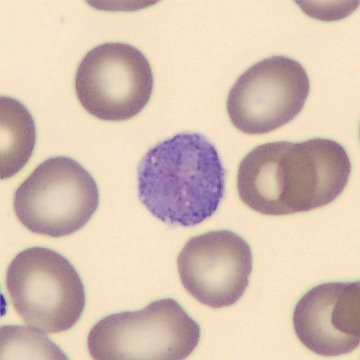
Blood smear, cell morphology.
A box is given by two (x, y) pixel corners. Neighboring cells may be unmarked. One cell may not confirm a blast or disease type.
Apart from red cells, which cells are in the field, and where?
Giant platelet: (132, 128)-(228, 229)